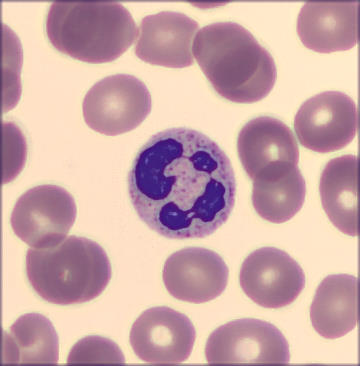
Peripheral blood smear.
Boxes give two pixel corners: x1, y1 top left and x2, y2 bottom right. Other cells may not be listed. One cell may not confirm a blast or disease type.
Neutrophil: x1=127 y1=125 x2=237 y2=240